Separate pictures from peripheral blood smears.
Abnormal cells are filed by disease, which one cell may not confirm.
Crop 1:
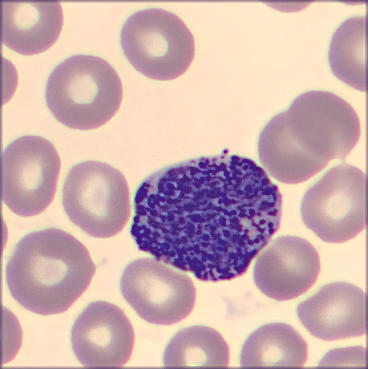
Basophil.
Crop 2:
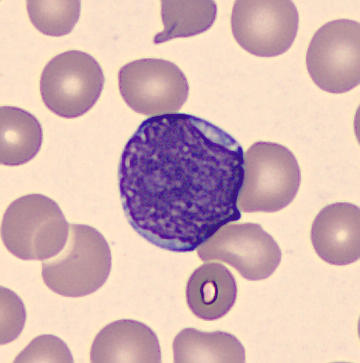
Lymphoblast.
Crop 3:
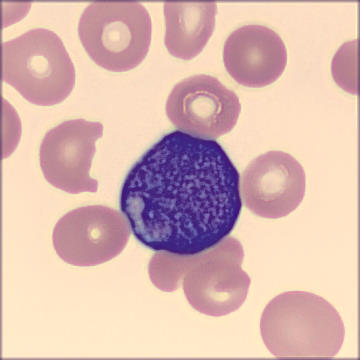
Undifferentiated blast.
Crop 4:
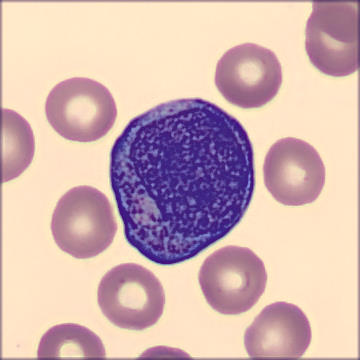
Acute promyelocytic leukemia (AML-M3) cell.
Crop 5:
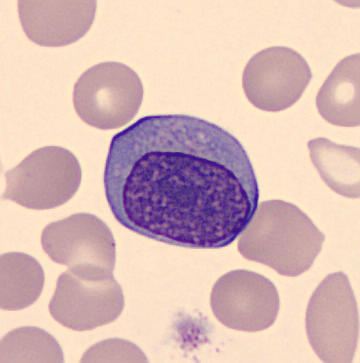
Hyperbasophilic/activated lymphocyte.
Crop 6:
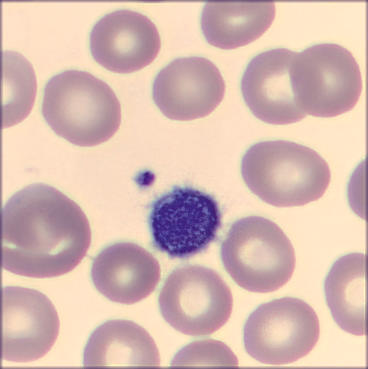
Giant platelet.
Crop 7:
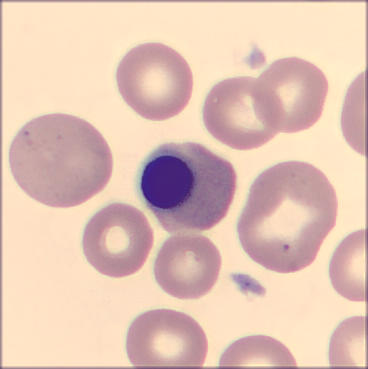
Erythroblast.
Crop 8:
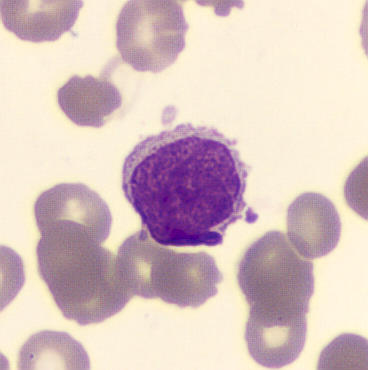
Acute promyelocytic leukemia (AML-M3) cell.